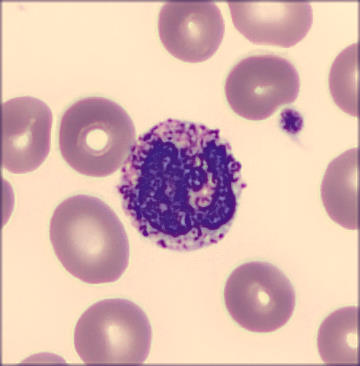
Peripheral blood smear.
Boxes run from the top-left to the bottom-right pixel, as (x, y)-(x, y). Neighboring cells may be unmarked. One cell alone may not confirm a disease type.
(116, 117)-(243, 254): basophil